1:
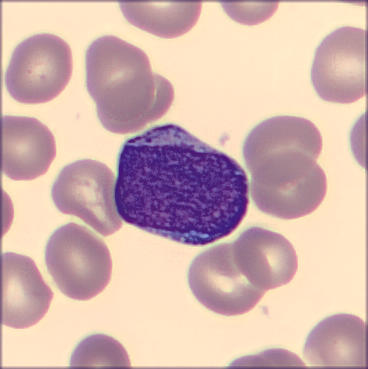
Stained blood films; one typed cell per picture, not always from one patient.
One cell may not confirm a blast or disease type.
Myeloblast.
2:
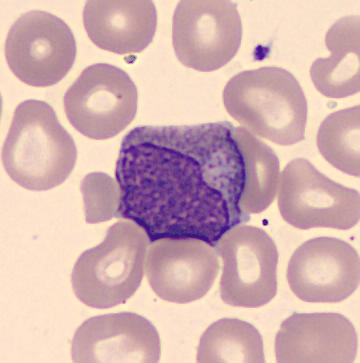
Myelocyte.
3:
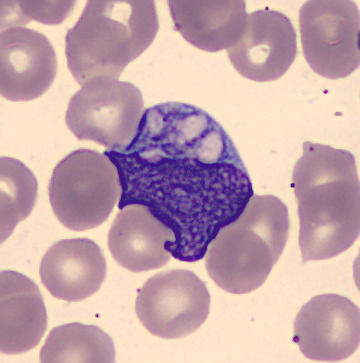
Myeloblast.
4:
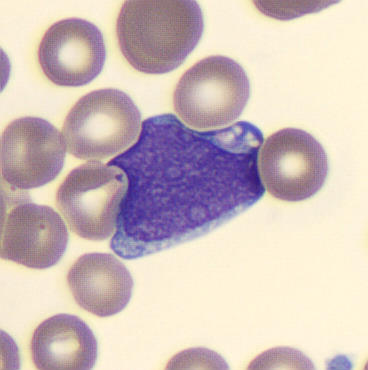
Myeloblast.
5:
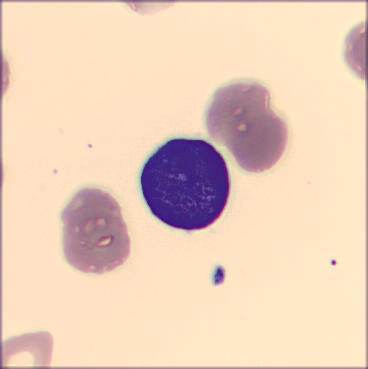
Lymphocyte.
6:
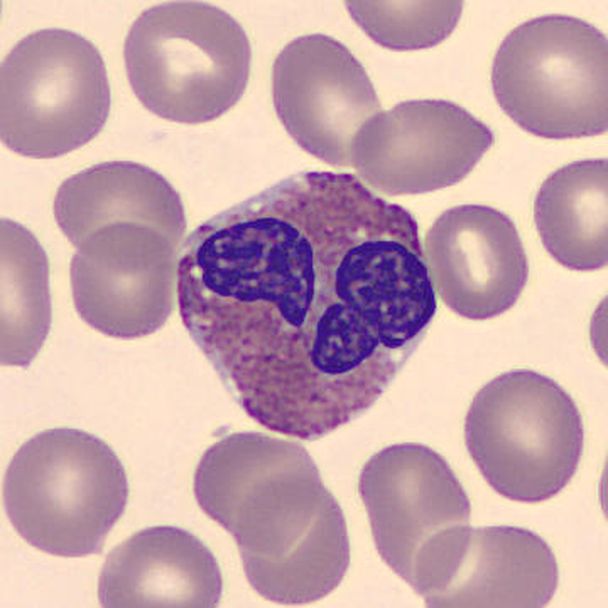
Eosinophil.
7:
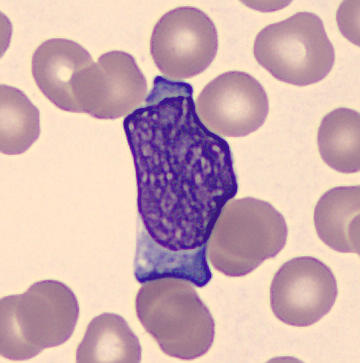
Lymphoblast.
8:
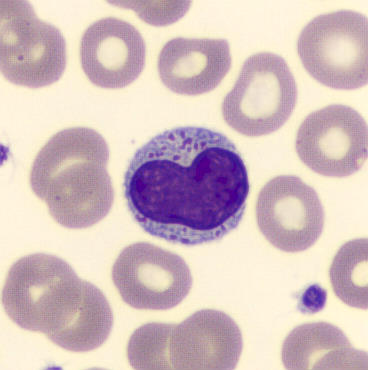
Large granular lymphocyte.